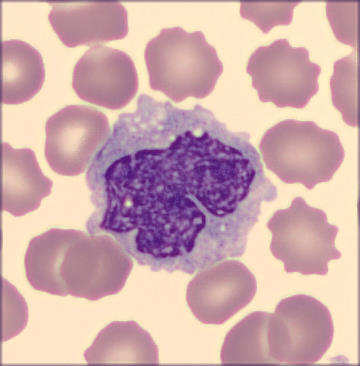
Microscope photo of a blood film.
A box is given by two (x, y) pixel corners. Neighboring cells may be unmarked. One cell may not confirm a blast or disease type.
(81, 96)-(273, 275): monocyte